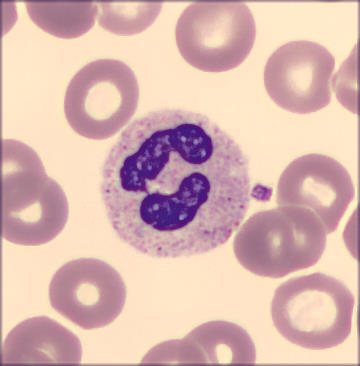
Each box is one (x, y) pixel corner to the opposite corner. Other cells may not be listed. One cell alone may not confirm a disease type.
Peripheral blood smear.
Neutrophil: (99, 105) to (250, 260)